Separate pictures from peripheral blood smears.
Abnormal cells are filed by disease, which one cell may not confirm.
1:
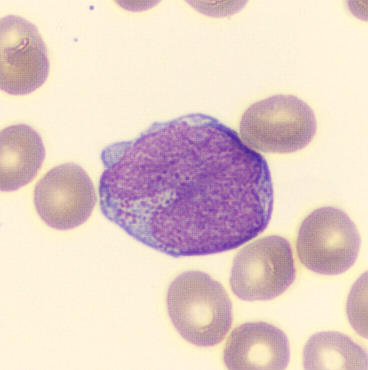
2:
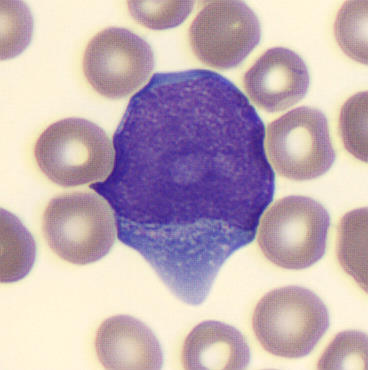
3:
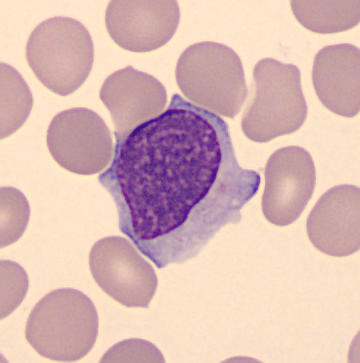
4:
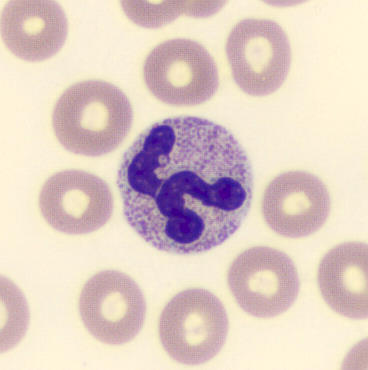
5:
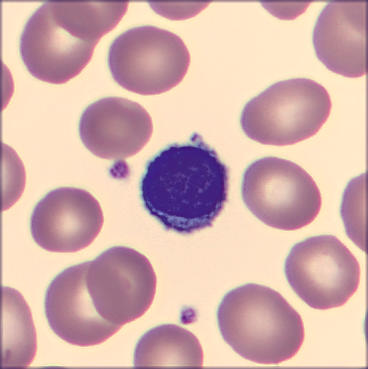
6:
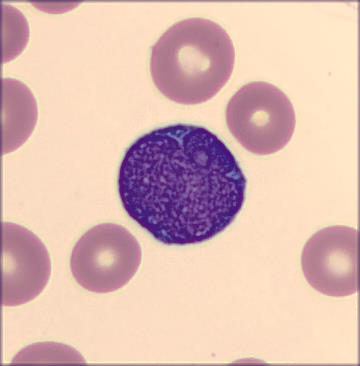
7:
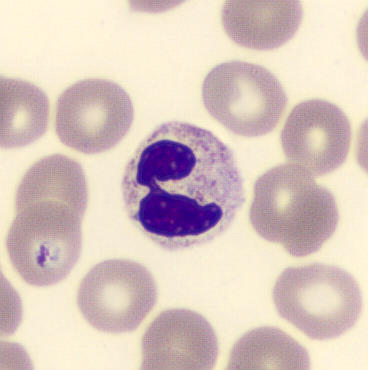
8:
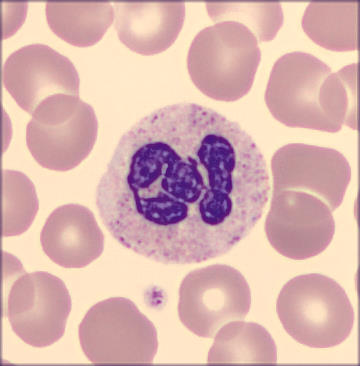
1: acute promyelocytic leukemia (AML-M3) cell
2: undifferentiated blast
3: hyperbasophilic/activated lymphocyte
4: neutrophil
5: lymphocyte
6: lymphoblast
7: neutrophil
8: neutrophil